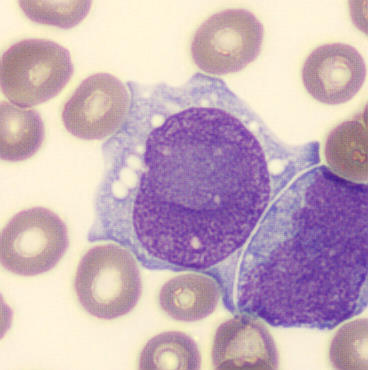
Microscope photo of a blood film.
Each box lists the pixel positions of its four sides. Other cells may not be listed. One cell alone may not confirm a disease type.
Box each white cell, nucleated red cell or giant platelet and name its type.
Myeloblast: left=91, top=64, right=316, bottom=279
Myeloblast: left=244, top=143, right=363, bottom=336